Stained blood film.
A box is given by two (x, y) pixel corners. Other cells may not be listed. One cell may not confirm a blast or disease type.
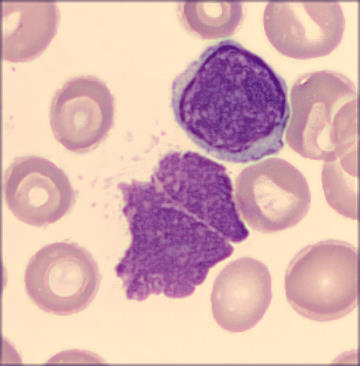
Lysed cell: (110, 154)-(250, 317)
Chronic lymphocytic leukemia cell: (170, 41)-(289, 164)